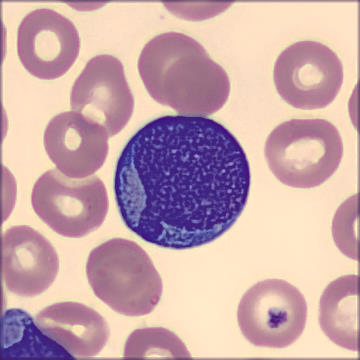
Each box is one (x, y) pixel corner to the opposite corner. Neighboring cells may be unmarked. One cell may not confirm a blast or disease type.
Microscope photo of a blood film.
(112, 113) to (253, 253): monoblast